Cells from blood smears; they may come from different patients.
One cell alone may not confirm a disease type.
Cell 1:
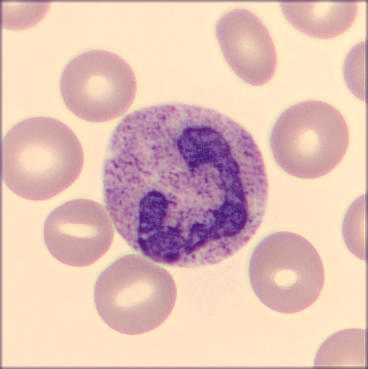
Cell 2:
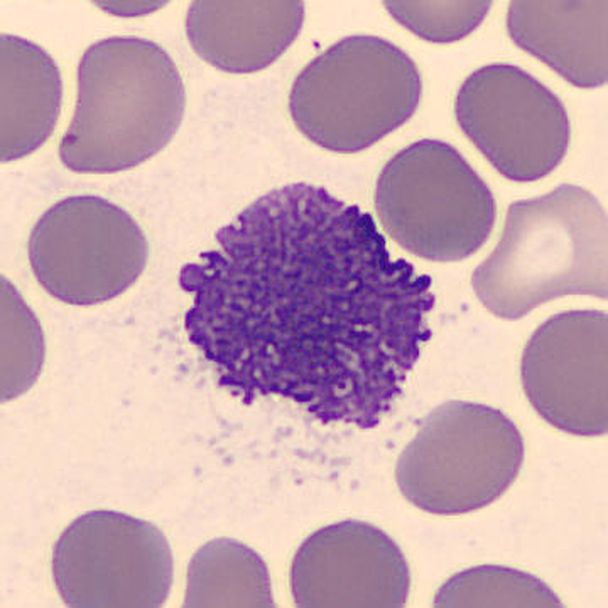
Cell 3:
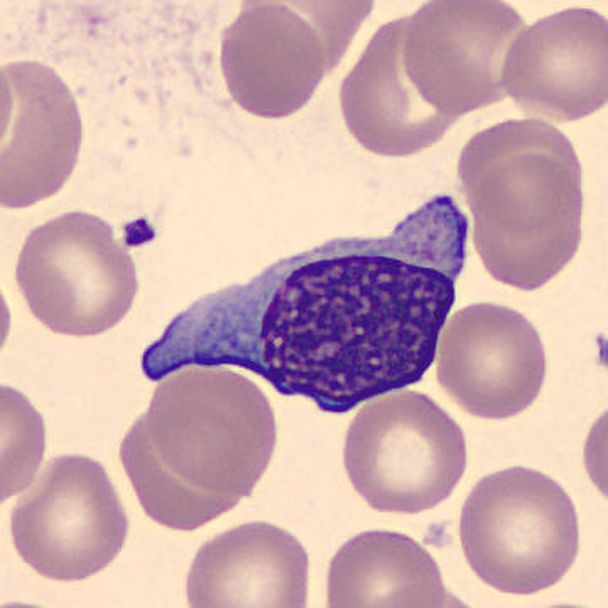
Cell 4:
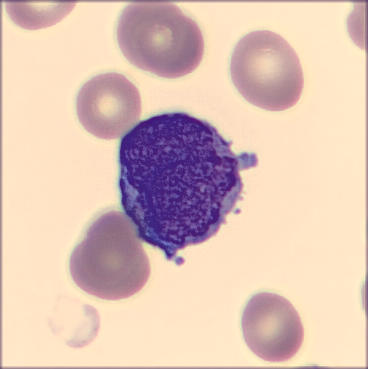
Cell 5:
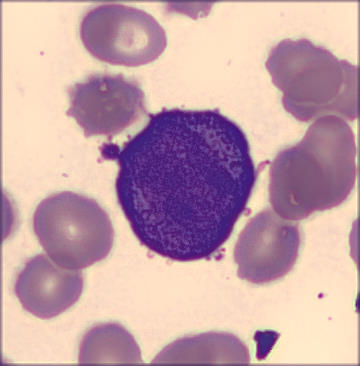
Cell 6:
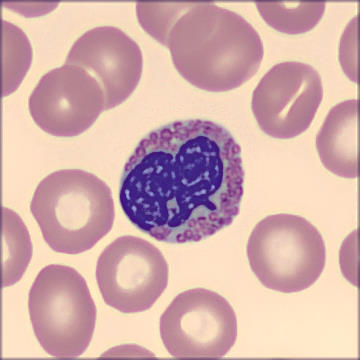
Cell 1: neutrophil
Cell 2: lysed cell
Cell 3: marginal zone lymphoma cell
Cell 4: acute promyelocytic leukemia (AML-M3) cell
Cell 5: acute promyelocytic leukemia (AML-M3) cell
Cell 6: eosinophil